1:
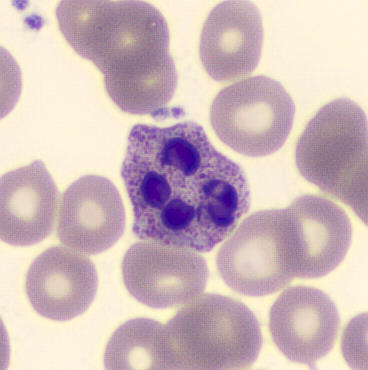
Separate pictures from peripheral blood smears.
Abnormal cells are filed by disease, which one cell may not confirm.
Neutrophil.
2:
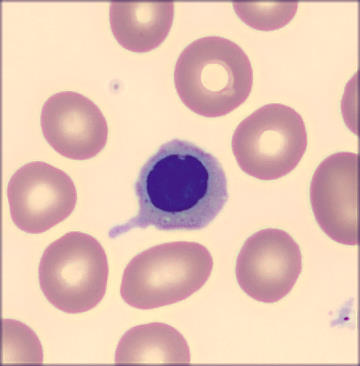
Erythroblast.